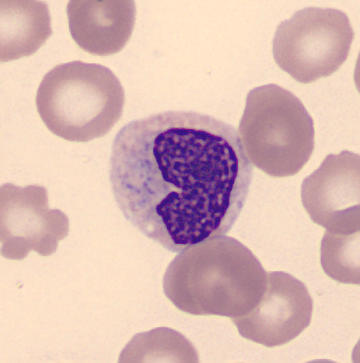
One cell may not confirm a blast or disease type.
Blood smear, cell morphology.
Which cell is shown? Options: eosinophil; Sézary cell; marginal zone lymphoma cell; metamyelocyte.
Metamyelocyte.